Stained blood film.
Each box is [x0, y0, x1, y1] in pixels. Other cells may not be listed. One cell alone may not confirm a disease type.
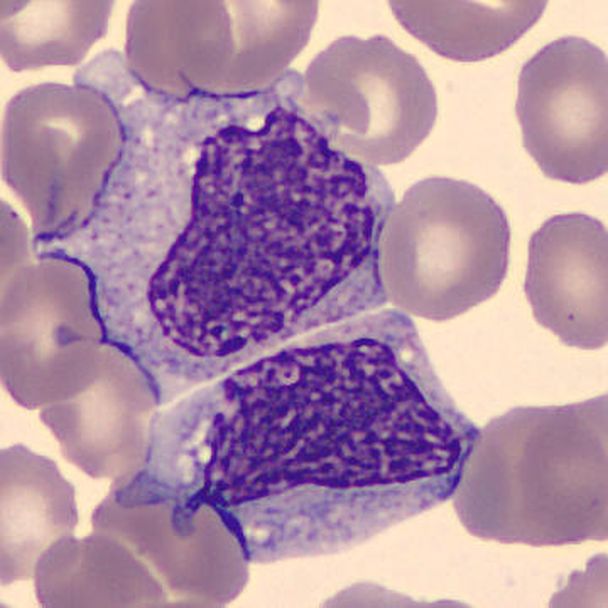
Myelocyte: [48, 50, 403, 388]
Myelocyte: [200, 309, 475, 561]